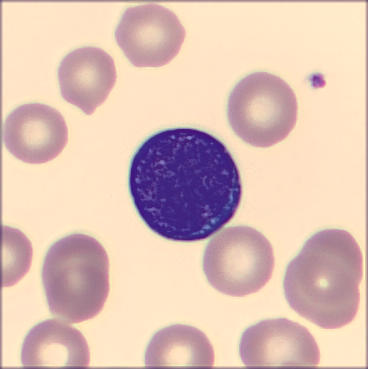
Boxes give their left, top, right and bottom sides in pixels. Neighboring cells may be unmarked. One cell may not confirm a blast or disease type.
Peripheral blood smear.
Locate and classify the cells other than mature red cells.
Lymphoblast: left=127, top=124, right=243, bottom=242